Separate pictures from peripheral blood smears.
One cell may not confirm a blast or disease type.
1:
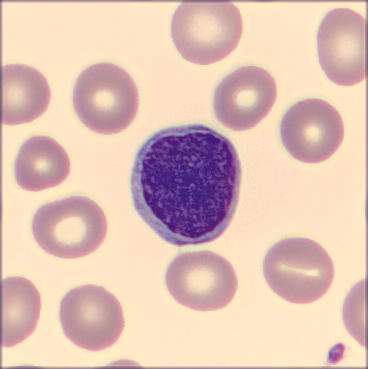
Chronic lymphocytic leukemia cell.
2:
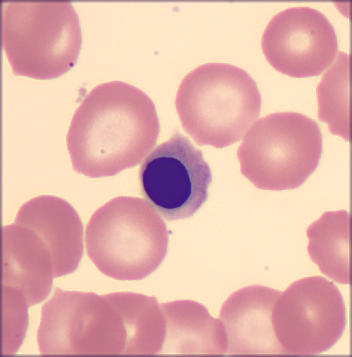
Erythroblast.
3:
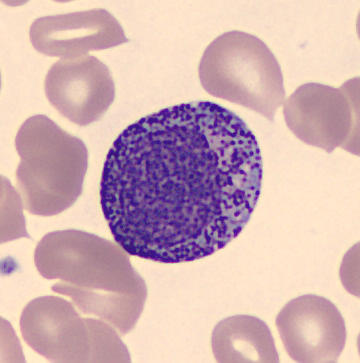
Promyelocyte.